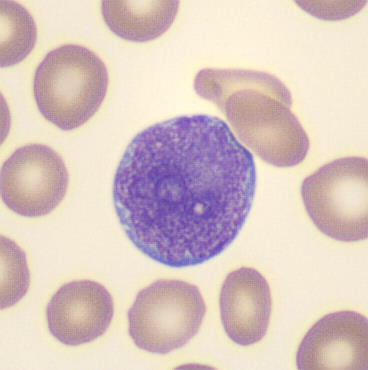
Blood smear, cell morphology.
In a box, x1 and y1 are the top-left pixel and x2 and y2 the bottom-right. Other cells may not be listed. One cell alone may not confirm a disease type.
Undifferentiated blast: x1=108 y1=110 x2=259 y2=271